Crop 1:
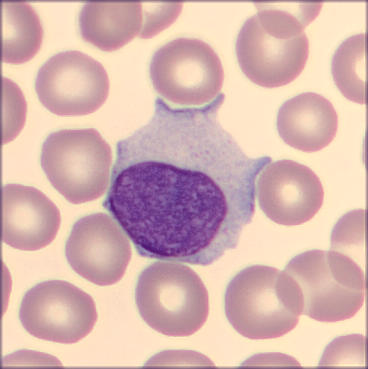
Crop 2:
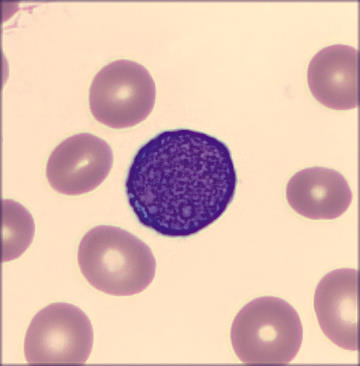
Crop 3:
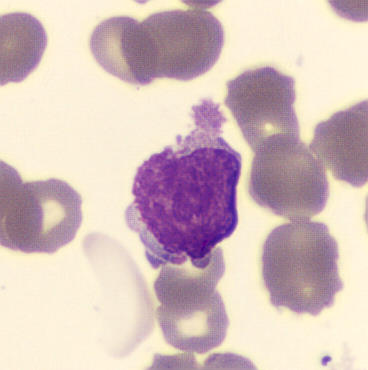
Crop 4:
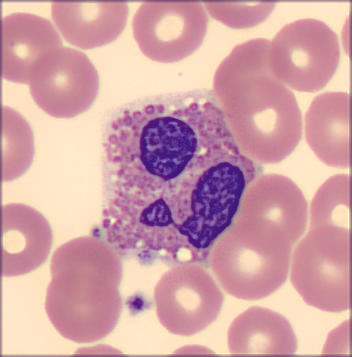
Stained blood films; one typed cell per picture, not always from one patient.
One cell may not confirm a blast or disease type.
Crop 1: hyperbasophilic/activated lymphocyte
Crop 2: lymphoblast
Crop 3: acute promyelocytic leukemia (AML-M3) cell
Crop 4: eosinophil